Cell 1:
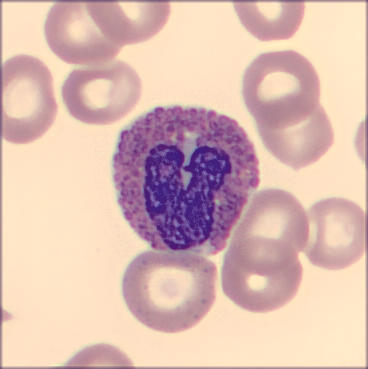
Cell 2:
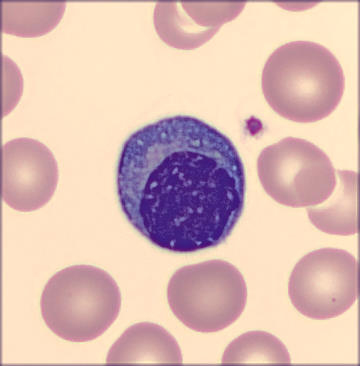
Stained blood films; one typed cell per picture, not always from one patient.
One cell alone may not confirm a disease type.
Cell 1: eosinophil
Cell 2: hyperbasophilic/activated lymphocyte